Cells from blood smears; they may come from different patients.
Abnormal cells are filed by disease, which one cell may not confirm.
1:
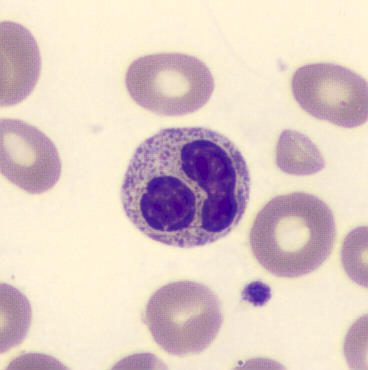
Neutrophil.
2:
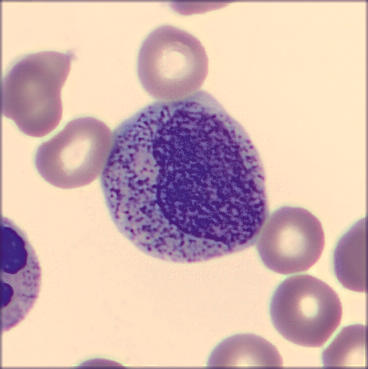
Myelocyte.
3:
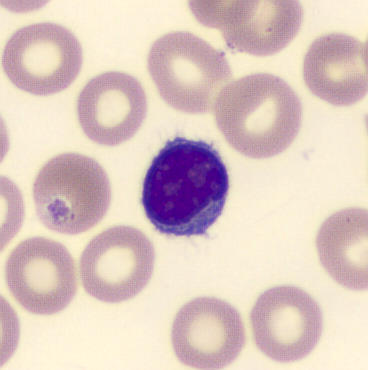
Lymphocyte.